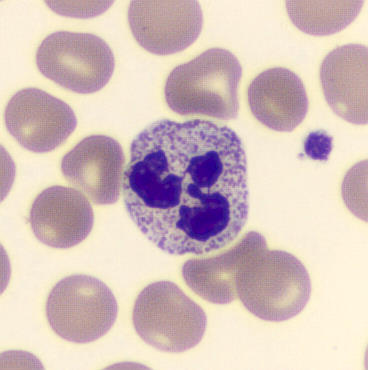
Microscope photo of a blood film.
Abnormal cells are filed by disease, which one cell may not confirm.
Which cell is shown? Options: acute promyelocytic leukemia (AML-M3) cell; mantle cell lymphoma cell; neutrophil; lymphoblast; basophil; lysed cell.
The cell is a neutrophil.